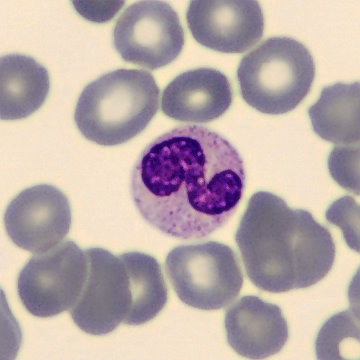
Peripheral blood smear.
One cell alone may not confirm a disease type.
Neutrophil.